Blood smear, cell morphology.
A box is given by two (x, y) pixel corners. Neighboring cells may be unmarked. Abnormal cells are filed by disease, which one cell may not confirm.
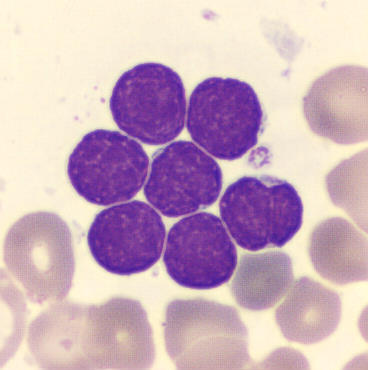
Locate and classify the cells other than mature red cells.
7 cells are marked: follicular lymphoma cell (7).
Follicular lymphoma cell: (64, 126)-(147, 205)
Follicular lymphoma cell: (85, 200)-(167, 276)
Follicular lymphoma cell: (108, 60)-(188, 145)
Follicular lymphoma cell: (143, 140)-(223, 218)
Follicular lymphoma cell: (162, 210)-(237, 291)
Follicular lymphoma cell: (187, 74)-(265, 159)
Follicular lymphoma cell: (217, 173)-(306, 252)